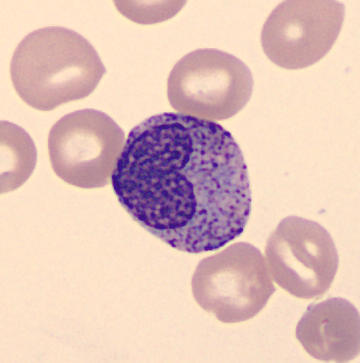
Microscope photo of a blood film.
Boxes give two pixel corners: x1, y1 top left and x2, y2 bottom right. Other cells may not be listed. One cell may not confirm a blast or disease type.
Metamyelocyte: x1=109 y1=109 x2=253 y2=256